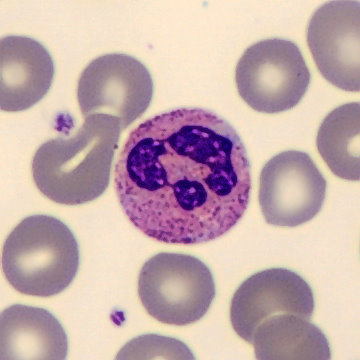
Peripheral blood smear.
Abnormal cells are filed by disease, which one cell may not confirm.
Classified as a neutrophil.